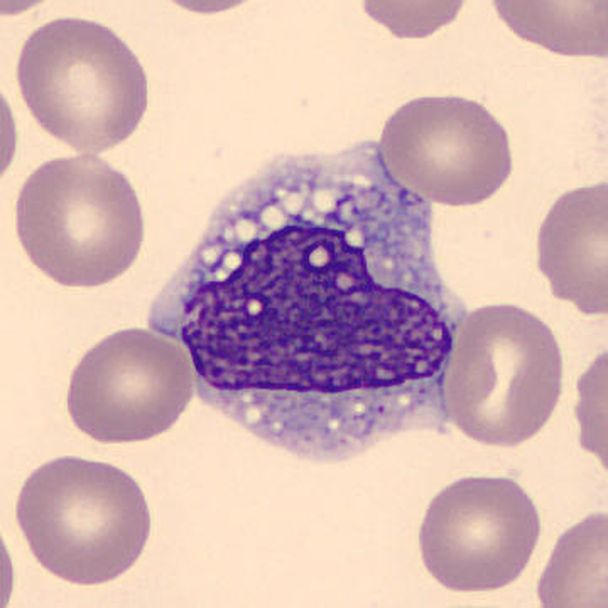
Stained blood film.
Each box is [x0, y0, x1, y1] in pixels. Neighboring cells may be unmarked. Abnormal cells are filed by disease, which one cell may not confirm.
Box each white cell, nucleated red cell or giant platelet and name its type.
Monocyte: [150, 138, 463, 465]